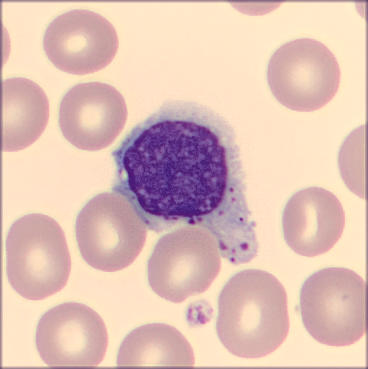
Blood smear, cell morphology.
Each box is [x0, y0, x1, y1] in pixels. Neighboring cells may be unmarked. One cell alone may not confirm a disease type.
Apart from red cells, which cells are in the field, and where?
Large granular lymphocyte: [112, 101, 246, 236]